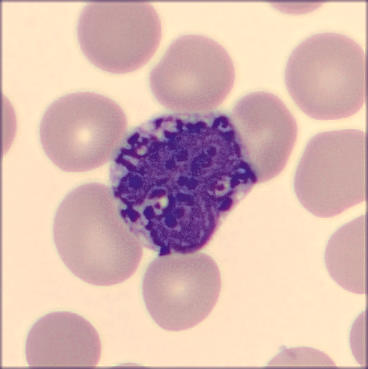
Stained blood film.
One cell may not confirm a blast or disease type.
Cell type: basophil.